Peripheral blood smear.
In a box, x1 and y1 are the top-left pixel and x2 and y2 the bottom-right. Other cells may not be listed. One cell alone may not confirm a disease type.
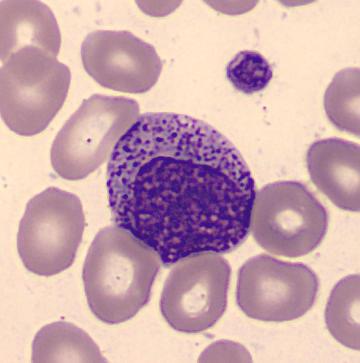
x1=102 y1=112 x2=257 y2=266: promyelocyte